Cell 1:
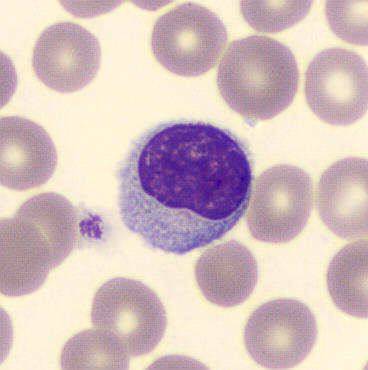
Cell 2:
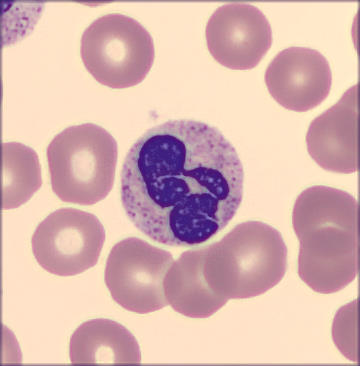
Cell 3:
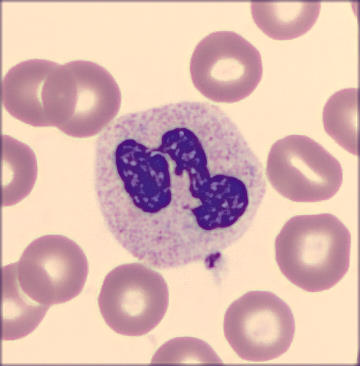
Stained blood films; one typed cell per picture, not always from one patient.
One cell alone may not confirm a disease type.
Cell 1: hyperbasophilic/activated lymphocyte
Cell 2: neutrophil
Cell 3: neutrophil